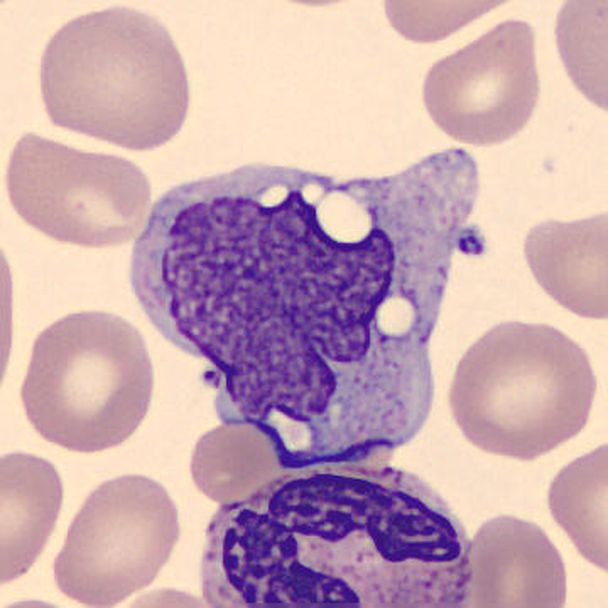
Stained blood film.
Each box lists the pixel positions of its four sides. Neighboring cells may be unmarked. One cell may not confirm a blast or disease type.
left=129, top=153, right=470, bottom=475: monocyte